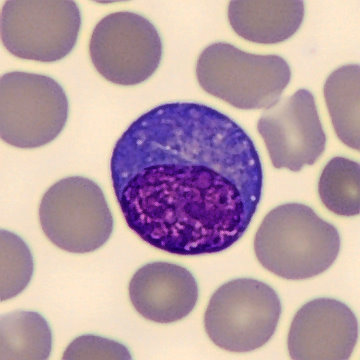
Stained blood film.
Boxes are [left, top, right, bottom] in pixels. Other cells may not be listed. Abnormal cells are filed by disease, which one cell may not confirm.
[107, 98, 267, 258]: hyperbasophilic/activated lymphocyte